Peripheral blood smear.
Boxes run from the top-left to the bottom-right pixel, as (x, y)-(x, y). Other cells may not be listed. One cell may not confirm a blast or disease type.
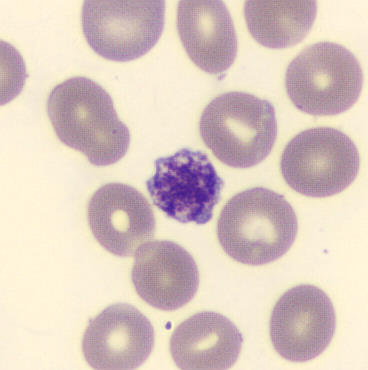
Giant platelet: (144, 147)-(225, 224)